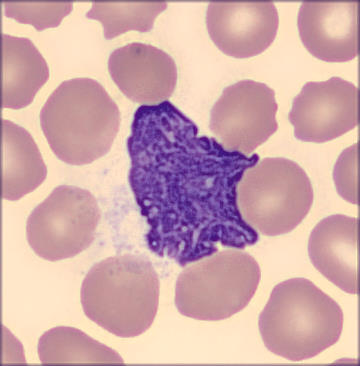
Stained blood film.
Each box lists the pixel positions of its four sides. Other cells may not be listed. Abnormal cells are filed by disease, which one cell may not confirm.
Lysed cell: left=124, top=99, right=258, bottom=268